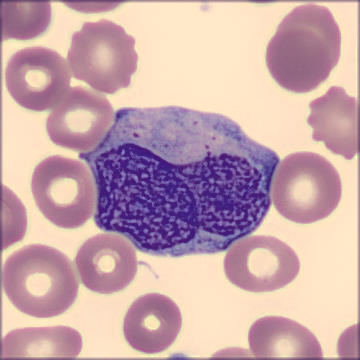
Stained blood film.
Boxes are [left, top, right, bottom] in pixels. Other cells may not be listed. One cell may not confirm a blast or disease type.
Acute promyelocytic leukemia (AML-M3) cell: [84, 102, 281, 260]